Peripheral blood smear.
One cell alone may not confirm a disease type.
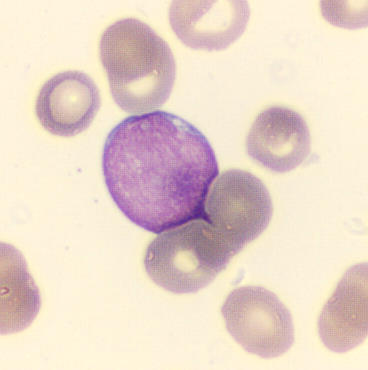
Cell type: lymphoblast.